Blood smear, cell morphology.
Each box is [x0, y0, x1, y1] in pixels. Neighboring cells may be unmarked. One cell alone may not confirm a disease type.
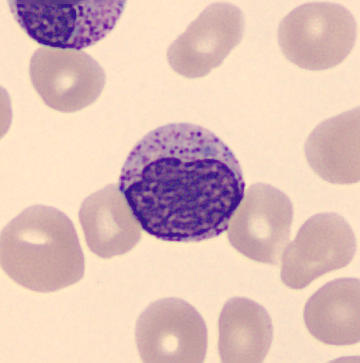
[119, 120, 247, 246]: myelocyte